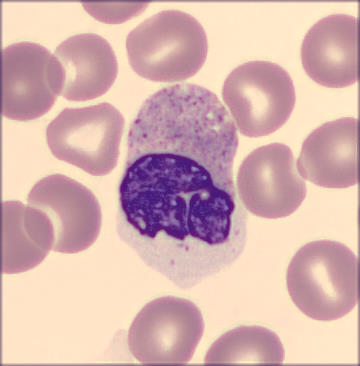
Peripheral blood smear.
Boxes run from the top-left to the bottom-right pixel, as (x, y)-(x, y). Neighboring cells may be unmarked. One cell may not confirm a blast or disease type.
Neutrophil: (115, 81)-(247, 292)